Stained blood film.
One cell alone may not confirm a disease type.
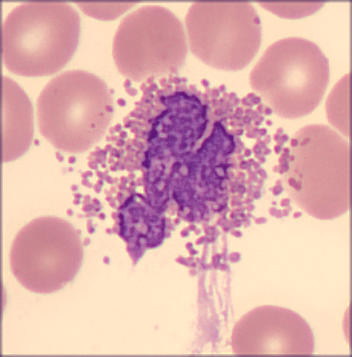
Eosinophil.